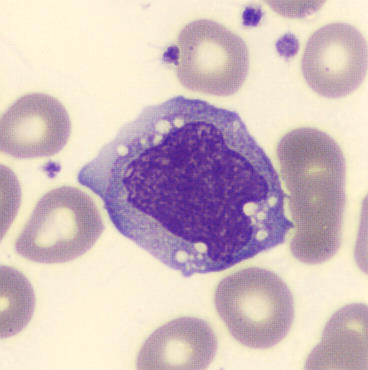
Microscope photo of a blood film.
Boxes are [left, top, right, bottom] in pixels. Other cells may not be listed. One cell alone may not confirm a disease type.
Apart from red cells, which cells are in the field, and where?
Monocyte: [76, 94, 292, 279]